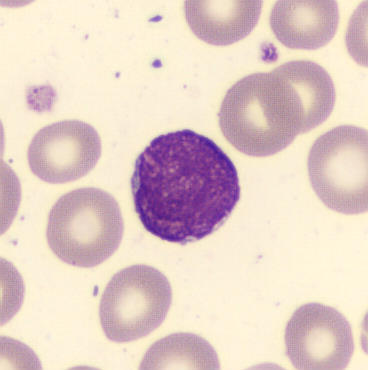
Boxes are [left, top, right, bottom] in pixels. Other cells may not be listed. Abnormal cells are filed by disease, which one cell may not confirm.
Blood smear, cell morphology.
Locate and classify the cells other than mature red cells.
Mantle cell lymphoma cell: [128, 127, 242, 246]